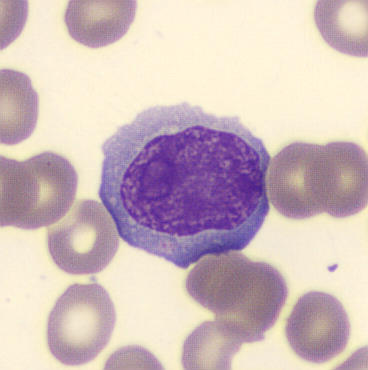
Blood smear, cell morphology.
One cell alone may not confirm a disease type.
Classified as a hyperbasophilic/activated lymphocyte.